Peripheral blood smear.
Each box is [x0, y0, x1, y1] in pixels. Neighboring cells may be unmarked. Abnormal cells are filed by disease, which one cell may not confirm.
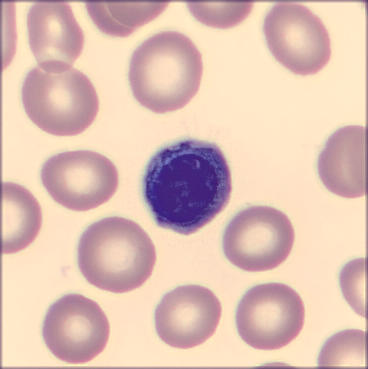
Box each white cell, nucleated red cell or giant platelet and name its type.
Erythroblast: [140, 134, 232, 235]